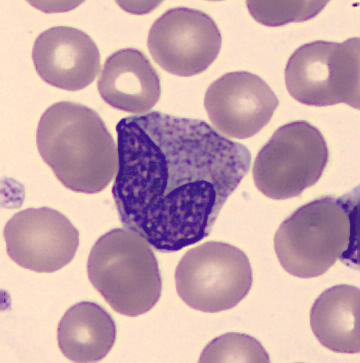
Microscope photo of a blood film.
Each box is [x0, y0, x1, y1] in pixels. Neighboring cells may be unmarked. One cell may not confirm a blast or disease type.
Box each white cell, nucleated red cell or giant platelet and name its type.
Metamyelocyte: [110, 106, 249, 255]
Metamyelocyte: [332, 179, 360, 278]